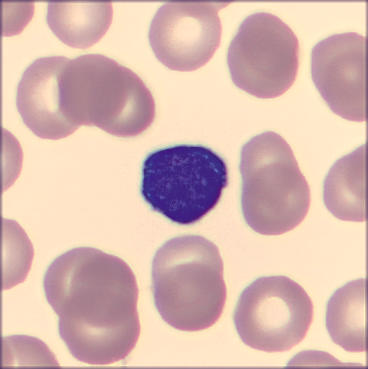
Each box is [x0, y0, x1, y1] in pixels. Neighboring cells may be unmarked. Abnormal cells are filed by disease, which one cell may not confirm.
Microscope photo of a blood film.
Lymphocyte: [137, 141, 229, 224]